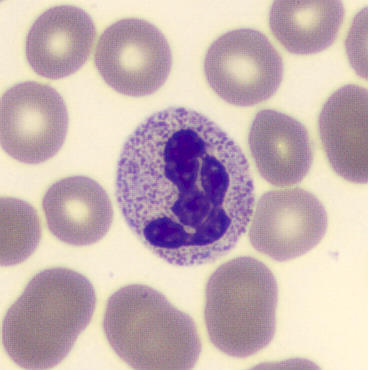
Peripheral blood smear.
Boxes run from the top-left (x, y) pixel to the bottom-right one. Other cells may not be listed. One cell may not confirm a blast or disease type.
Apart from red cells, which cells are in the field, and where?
Neutrophil: (112, 106) to (258, 269)